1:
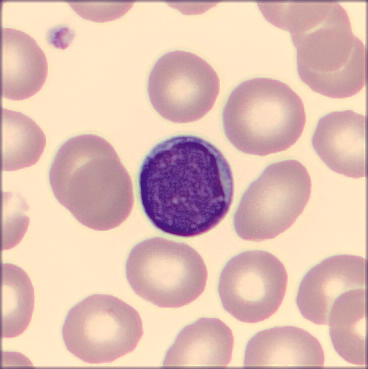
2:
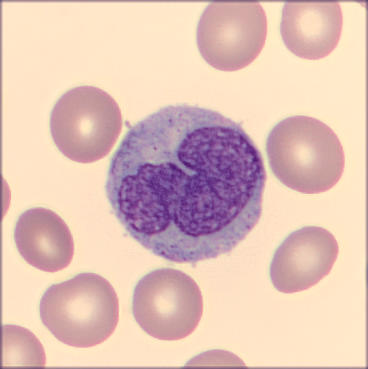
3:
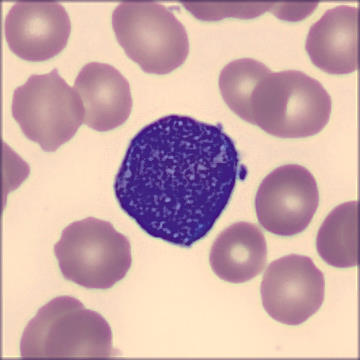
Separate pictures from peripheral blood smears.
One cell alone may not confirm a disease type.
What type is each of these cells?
1: lymphocyte
2: monocyte
3: acute promyelocytic leukemia (AML-M3) cell